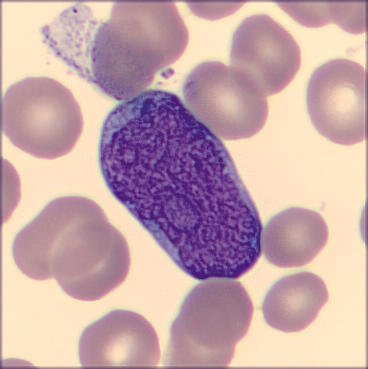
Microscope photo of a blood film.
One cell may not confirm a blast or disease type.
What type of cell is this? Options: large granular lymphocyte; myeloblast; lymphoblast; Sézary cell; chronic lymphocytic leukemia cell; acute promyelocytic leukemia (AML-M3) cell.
Myeloblast.